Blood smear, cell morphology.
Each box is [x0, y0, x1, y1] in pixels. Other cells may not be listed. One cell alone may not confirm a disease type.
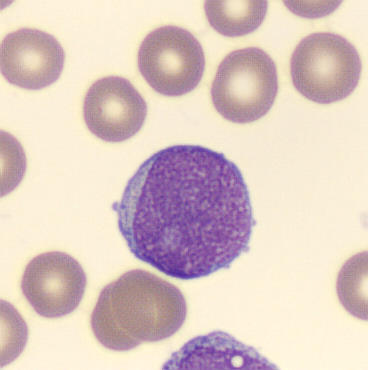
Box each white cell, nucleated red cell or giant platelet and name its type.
Undifferentiated blast: [115, 141, 258, 282]
Undifferentiated blast: [151, 328, 293, 369]